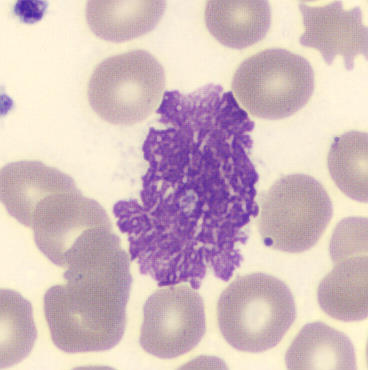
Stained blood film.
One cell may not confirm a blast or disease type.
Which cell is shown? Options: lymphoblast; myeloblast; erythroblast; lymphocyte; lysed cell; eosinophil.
This is a lysed cell.